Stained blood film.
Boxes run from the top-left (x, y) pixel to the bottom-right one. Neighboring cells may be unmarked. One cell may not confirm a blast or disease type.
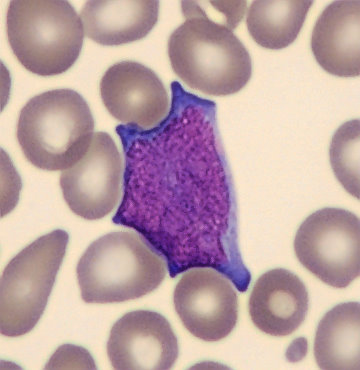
(108, 81) to (246, 290): undifferentiated blast